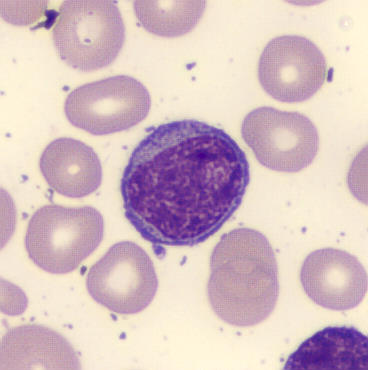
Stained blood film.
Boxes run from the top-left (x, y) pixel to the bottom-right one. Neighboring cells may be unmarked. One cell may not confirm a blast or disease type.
(119, 115) to (251, 249): lymphoblast